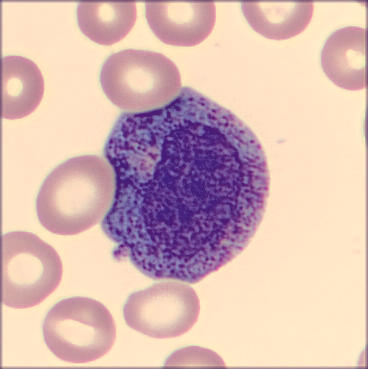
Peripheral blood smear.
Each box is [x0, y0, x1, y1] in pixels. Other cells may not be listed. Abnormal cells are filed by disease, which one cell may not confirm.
Promyelocyte: [95, 85, 268, 287]